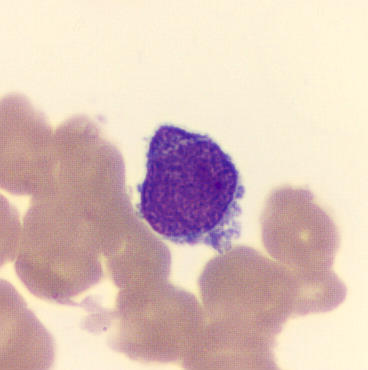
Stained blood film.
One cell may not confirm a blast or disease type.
Acute promyelocytic leukemia (AML-M3) cell.